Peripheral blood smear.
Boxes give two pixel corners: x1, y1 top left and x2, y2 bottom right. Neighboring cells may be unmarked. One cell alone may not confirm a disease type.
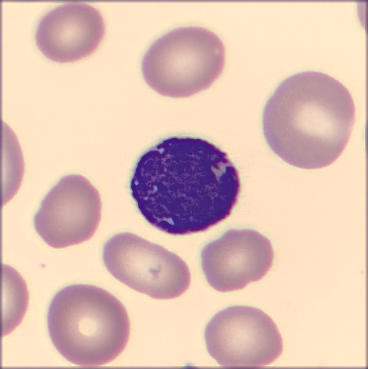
Basophil: x1=127 y1=133 x2=240 y2=237